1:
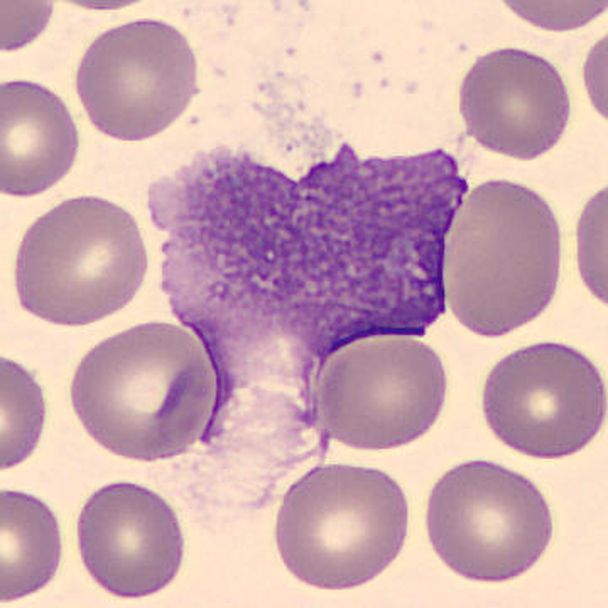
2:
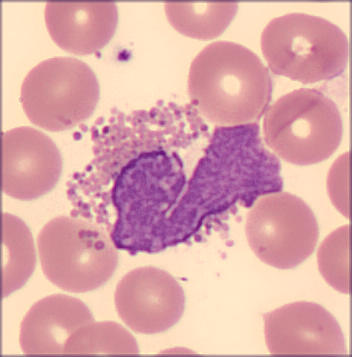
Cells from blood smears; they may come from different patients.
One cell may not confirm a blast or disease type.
1: lysed cell
2: eosinophil